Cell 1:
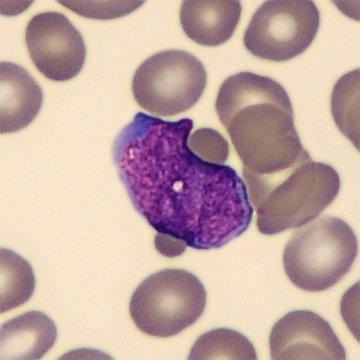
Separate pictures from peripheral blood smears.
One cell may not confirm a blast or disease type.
Undifferentiated blast.
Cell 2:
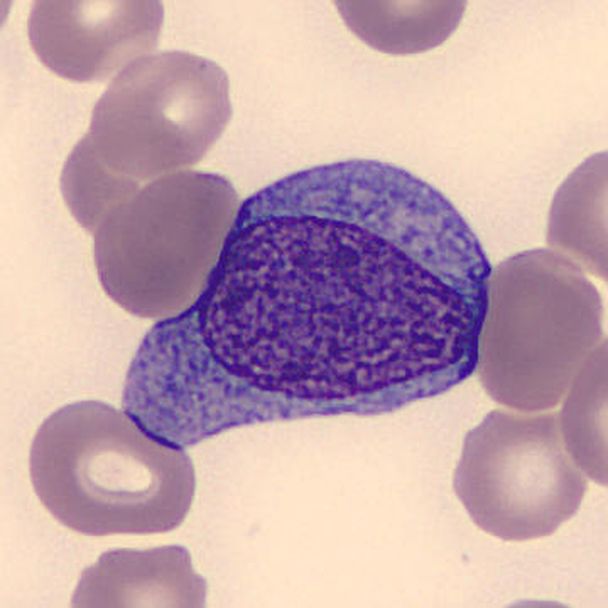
Monoblast.
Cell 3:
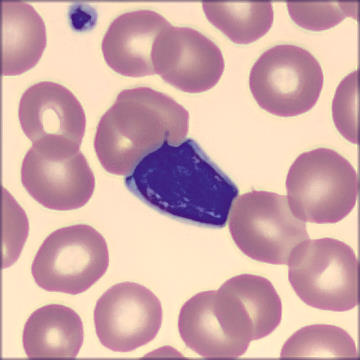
Chronic lymphocytic leukemia cell.